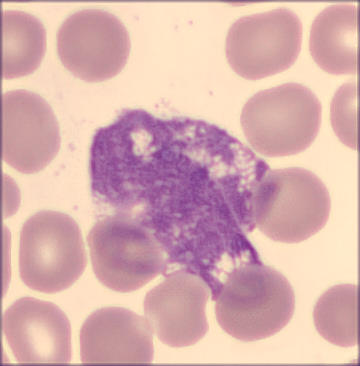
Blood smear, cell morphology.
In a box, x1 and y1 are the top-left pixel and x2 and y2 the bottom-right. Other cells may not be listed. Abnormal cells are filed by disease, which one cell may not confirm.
Lysed cell: x1=86 y1=108 x2=268 y2=296